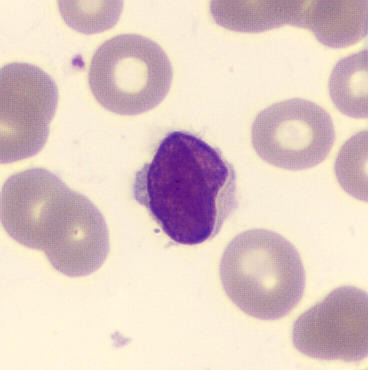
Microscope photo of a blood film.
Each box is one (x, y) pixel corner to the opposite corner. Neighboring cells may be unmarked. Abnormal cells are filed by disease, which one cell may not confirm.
Sézary cell: (135, 126) to (240, 247)